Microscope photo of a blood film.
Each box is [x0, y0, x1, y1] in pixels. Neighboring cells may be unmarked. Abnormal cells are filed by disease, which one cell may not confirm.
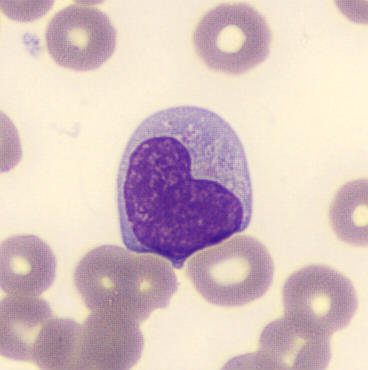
Hyperbasophilic/activated lymphocyte: [113, 105, 256, 268]